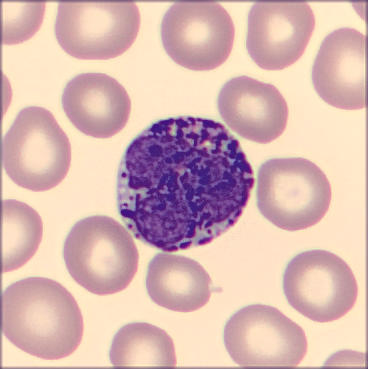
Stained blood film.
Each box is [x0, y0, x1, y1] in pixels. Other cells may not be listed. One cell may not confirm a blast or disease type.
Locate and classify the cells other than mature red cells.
Basophil: [113, 112, 254, 252]